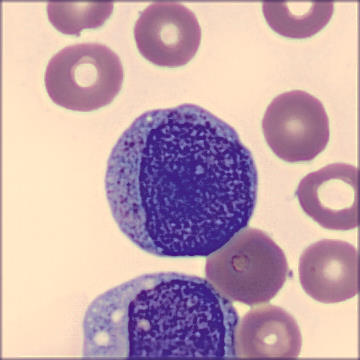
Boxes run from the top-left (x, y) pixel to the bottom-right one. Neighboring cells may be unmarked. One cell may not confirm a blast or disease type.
Microscope photo of a blood film.
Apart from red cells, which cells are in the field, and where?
Acute promyelocytic leukemia (AML-M3) cell: (89, 277) to (217, 360)
Acute promyelocytic leukemia (AML-M3) cell: (103, 102) to (261, 259)